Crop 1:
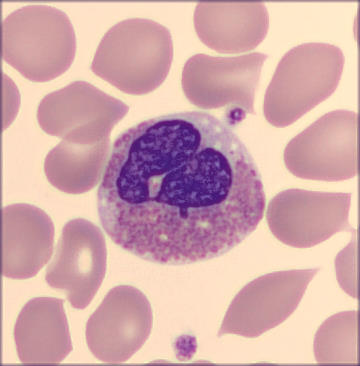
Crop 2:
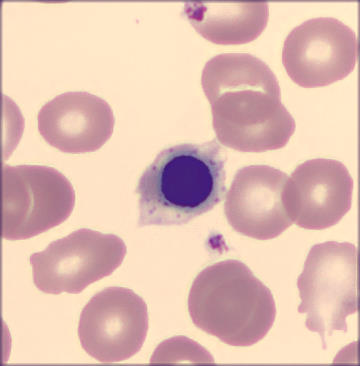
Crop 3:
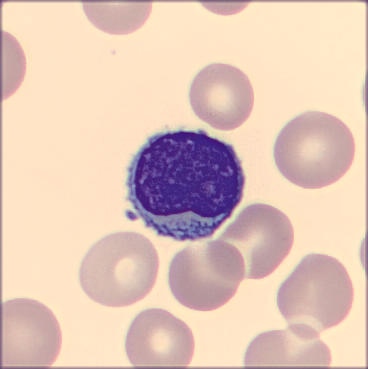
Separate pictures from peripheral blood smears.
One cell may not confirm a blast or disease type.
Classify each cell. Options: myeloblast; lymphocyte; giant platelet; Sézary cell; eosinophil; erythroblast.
Crop 1: eosinophil
Crop 2: erythroblast
Crop 3: lymphocyte